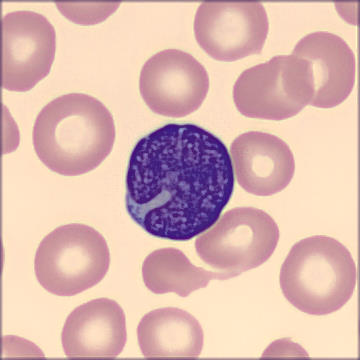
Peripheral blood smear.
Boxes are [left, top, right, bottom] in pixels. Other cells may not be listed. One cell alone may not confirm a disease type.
[124, 119, 235, 242]: undifferentiated blast